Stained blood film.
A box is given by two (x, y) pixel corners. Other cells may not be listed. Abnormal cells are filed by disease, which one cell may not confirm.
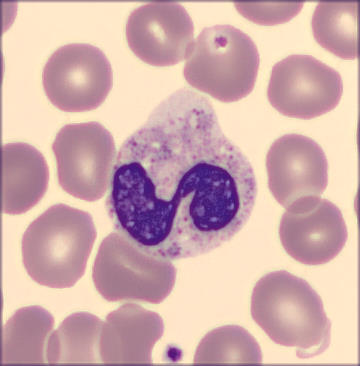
(106, 91)-(257, 261): neutrophil